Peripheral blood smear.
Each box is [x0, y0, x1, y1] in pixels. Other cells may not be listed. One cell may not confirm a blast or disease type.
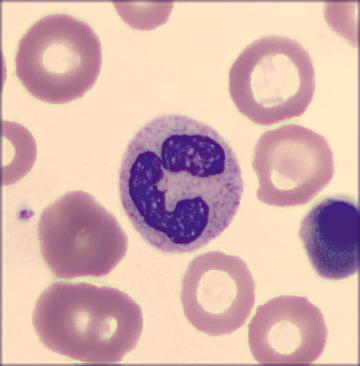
[117, 113, 244, 255]: neutrophil